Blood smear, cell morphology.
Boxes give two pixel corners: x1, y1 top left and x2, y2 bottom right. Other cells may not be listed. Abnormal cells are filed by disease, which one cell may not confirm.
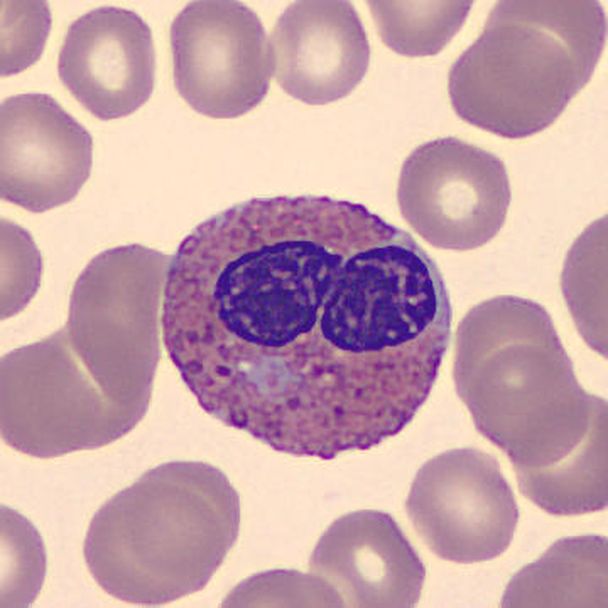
Eosinophil: x1=157 y1=188 x2=456 y2=462